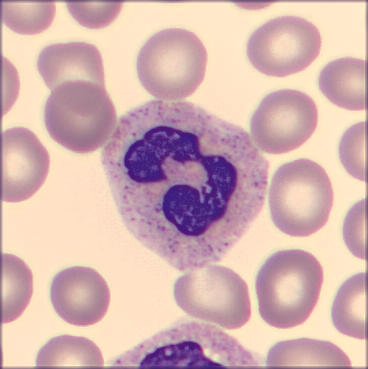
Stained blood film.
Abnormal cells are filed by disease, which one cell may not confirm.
The cell is a neutrophil.